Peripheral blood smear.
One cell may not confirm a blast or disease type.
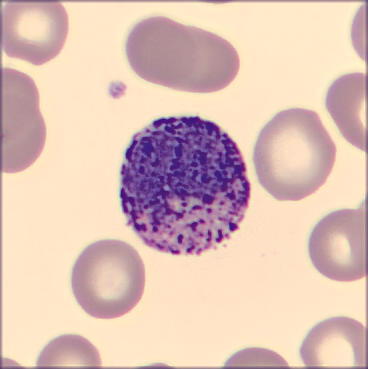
Basophil.